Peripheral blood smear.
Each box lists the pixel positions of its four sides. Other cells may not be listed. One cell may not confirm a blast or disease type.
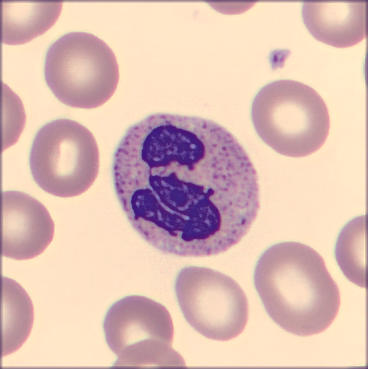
left=109, top=111, right=260, bottom=260: neutrophil